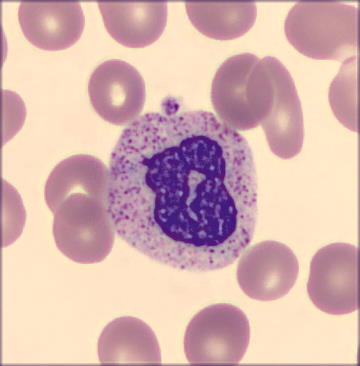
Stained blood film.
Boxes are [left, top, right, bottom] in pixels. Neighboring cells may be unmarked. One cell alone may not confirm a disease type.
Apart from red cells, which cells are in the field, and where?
Neutrophil: [104, 101, 259, 273]